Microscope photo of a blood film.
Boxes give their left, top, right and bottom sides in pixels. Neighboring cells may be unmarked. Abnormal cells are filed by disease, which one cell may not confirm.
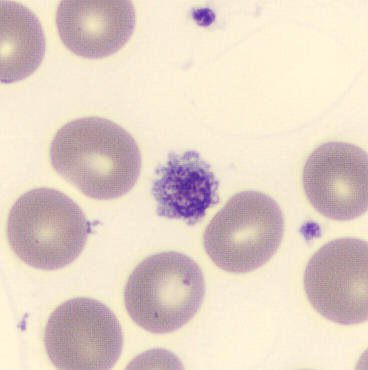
Giant platelet: left=150, top=152, right=220, bottom=223